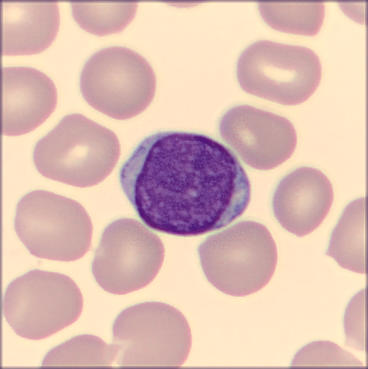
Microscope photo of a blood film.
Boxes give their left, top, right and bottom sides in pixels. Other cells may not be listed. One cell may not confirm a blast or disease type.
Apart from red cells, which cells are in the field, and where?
Chronic lymphocytic leukemia cell: left=119, top=127, right=250, bottom=238